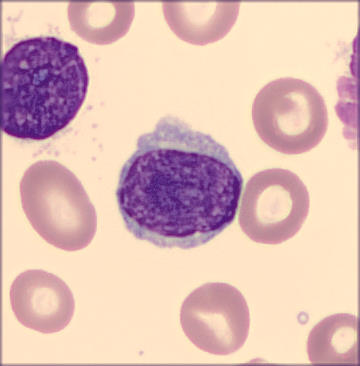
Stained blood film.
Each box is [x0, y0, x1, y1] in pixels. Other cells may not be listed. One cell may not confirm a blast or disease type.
3 cells are marked: chronic lymphocytic leukemia cell (3).
Chronic lymphocytic leukemia cell: [0, 34, 90, 142]
Chronic lymphocytic leukemia cell: [114, 117, 244, 252]
Chronic lymphocytic leukemia cell: [333, 21, 357, 177]